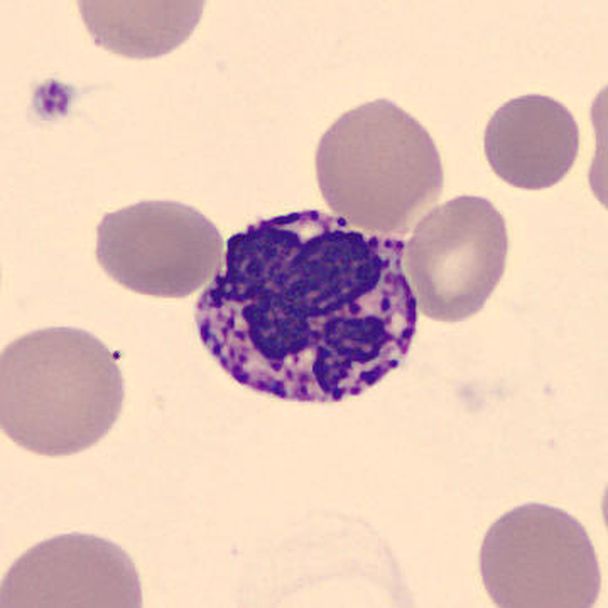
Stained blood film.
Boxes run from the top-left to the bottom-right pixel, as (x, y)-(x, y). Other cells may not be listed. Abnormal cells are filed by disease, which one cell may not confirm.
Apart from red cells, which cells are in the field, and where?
Basophil: (194, 204)-(420, 409)